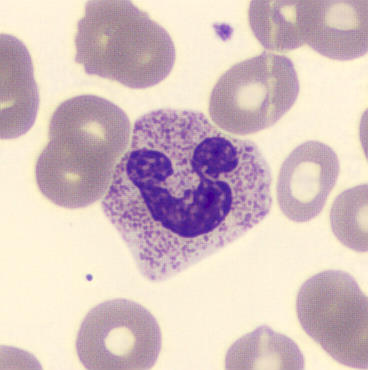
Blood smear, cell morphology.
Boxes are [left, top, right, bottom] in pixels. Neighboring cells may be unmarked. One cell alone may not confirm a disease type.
Neutrophil: [99, 106, 274, 284]